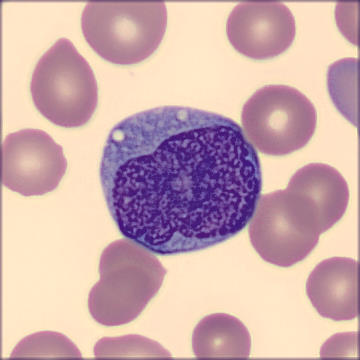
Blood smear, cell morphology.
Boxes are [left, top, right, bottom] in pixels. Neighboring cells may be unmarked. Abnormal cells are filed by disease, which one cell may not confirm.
Acute promyelocytic leukemia (AML-M3) cell: [98, 102, 264, 254]